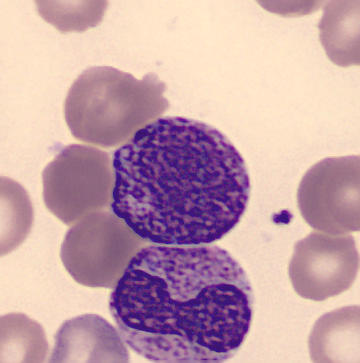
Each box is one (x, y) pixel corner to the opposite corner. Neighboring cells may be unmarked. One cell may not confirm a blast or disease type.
Blood smear, cell morphology.
(110, 114) to (251, 246): promyelocyte